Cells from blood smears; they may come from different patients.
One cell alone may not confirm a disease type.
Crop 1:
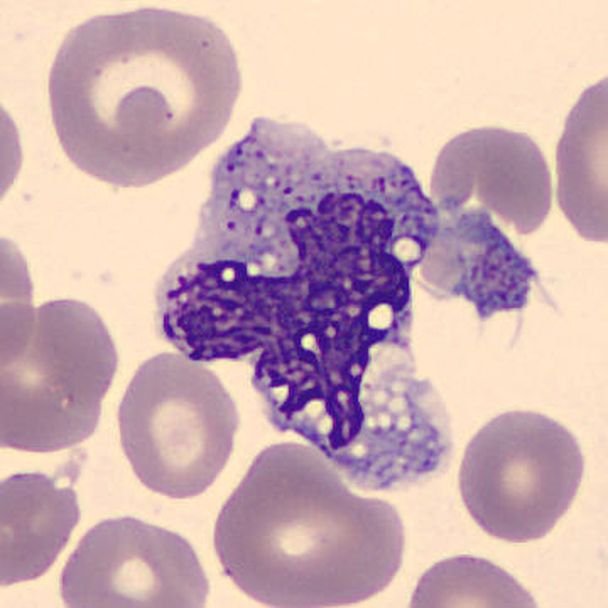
Monocyte.
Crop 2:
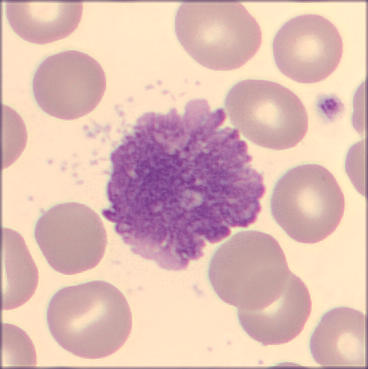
Lysed cell.
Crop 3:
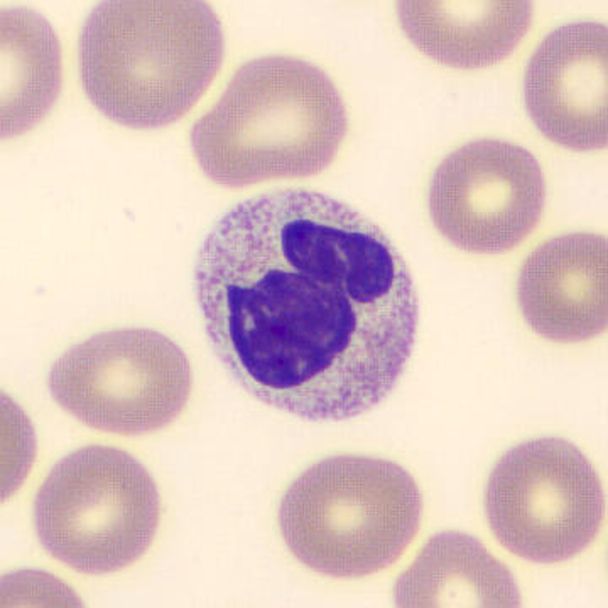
Neutrophil.
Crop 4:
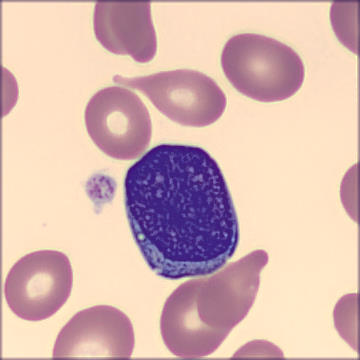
Undifferentiated blast.